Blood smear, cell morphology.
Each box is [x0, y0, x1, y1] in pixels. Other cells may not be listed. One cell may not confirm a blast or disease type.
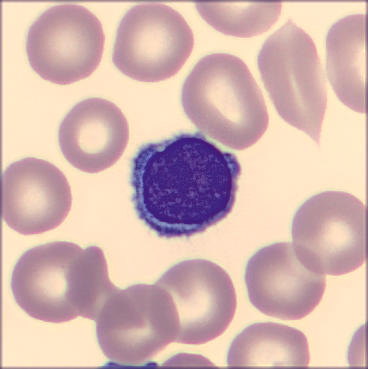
[127, 131, 240, 239]: lymphocyte